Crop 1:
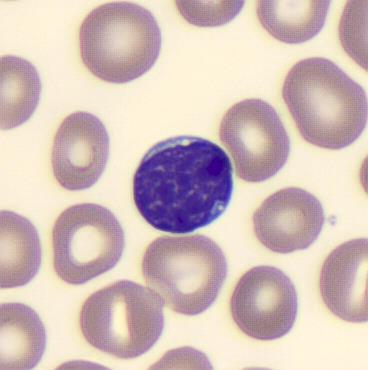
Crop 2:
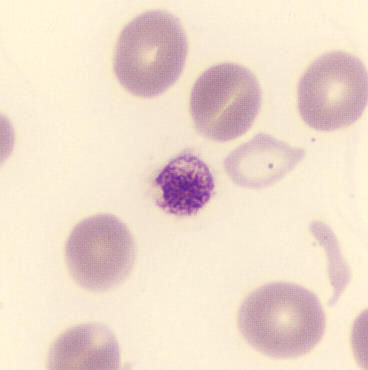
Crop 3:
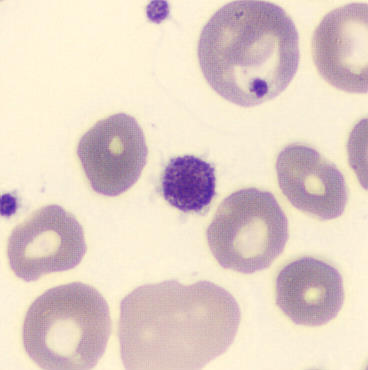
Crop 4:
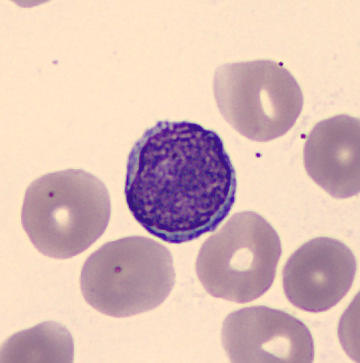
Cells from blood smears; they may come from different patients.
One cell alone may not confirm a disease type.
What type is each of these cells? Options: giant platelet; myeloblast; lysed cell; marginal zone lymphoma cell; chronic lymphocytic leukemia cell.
Crop 1: chronic lymphocytic leukemia cell
Crop 2: giant platelet
Crop 3: giant platelet
Crop 4: chronic lymphocytic leukemia cell